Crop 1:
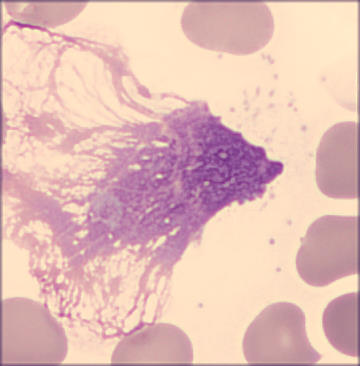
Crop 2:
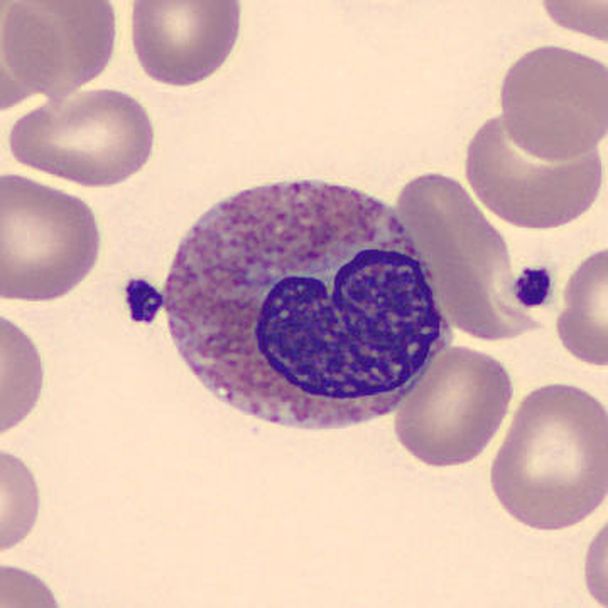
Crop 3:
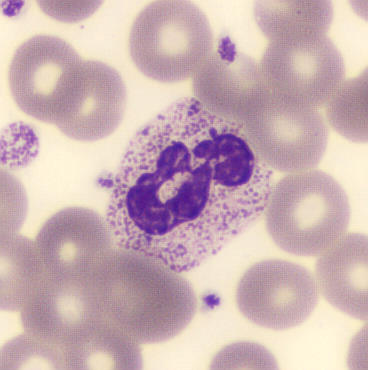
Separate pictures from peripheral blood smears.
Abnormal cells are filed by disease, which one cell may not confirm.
Crop 1: lysed cell
Crop 2: eosinophil
Crop 3: neutrophil